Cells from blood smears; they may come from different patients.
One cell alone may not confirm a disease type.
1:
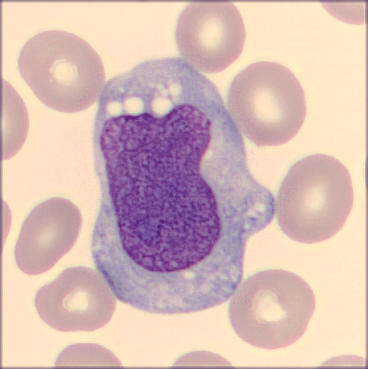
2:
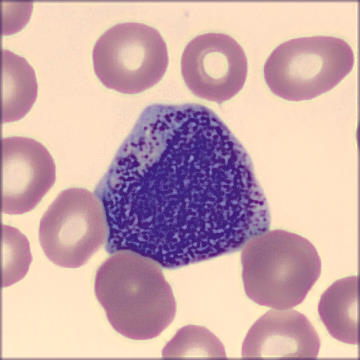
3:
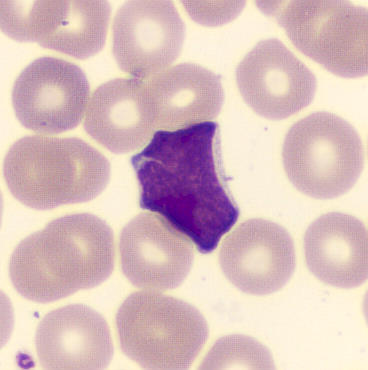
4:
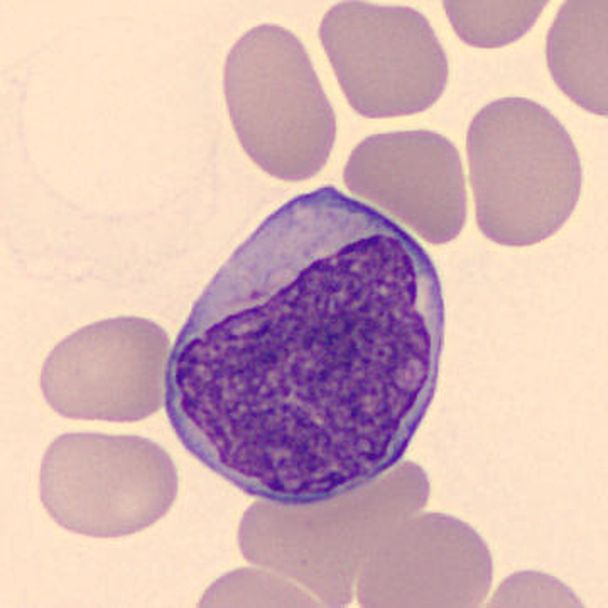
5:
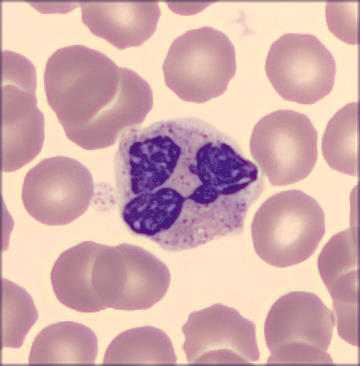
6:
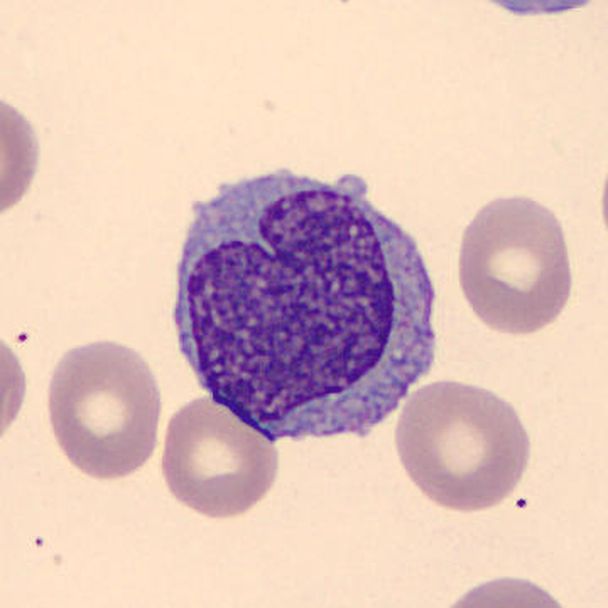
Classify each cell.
1: monoblast
2: promyelocyte
3: follicular lymphoma cell
4: marginal zone lymphoma cell
5: neutrophil
6: monoblast